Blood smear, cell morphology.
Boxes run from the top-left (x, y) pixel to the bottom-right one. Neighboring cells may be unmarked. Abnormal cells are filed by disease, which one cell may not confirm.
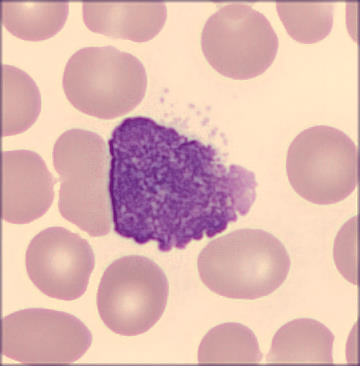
Lysed cell: (104, 113) to (245, 253)